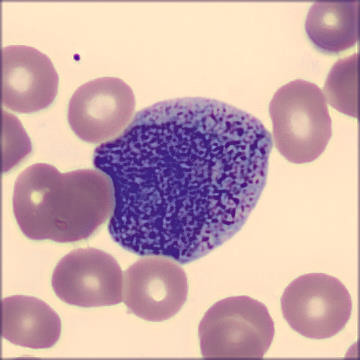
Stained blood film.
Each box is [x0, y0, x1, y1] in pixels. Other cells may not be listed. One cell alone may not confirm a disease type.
[93, 95, 272, 265]: acute promyelocytic leukemia (AML-M3) cell